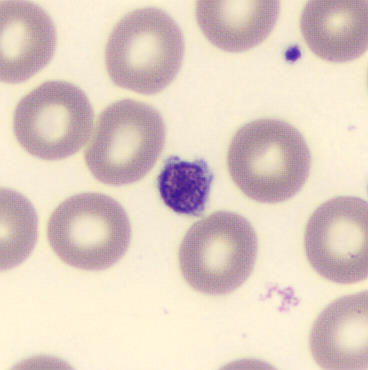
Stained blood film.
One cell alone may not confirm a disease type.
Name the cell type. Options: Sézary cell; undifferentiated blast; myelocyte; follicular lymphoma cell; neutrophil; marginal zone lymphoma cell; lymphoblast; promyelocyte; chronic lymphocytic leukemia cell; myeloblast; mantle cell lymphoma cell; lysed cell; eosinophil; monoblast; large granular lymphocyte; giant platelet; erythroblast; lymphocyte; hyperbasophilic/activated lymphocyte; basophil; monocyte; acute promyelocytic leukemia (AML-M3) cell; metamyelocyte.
The cell is a giant platelet.